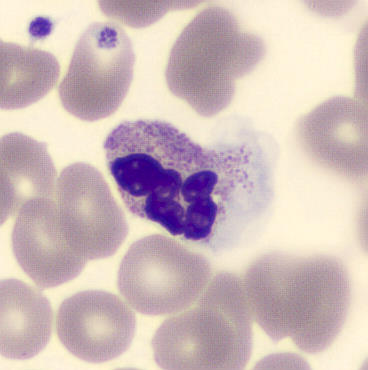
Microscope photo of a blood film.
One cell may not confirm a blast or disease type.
Neutrophil.